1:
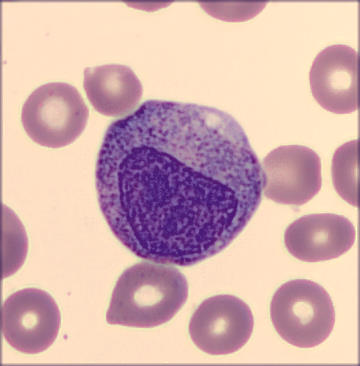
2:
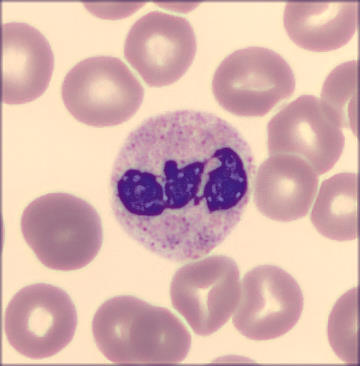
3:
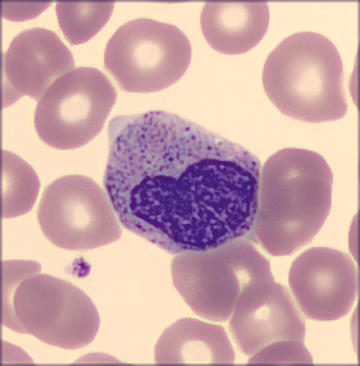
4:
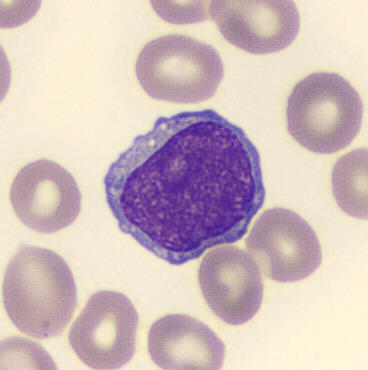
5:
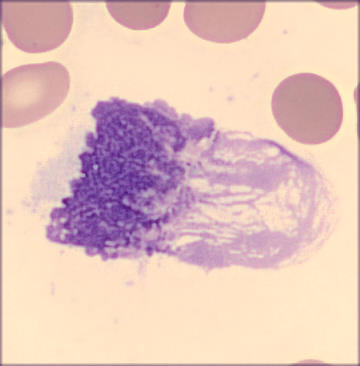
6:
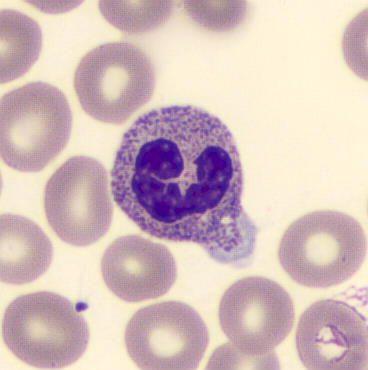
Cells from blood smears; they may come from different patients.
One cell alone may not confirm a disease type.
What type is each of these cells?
1: myelocyte
2: neutrophil
3: neutrophil
4: undifferentiated blast
5: lysed cell
6: neutrophil